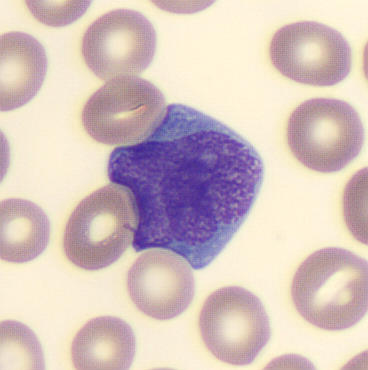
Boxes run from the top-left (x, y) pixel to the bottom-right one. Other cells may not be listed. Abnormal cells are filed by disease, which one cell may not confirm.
Microscope photo of a blood film.
Undifferentiated blast: (104, 101) to (270, 272)